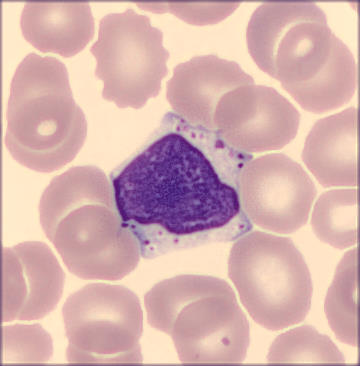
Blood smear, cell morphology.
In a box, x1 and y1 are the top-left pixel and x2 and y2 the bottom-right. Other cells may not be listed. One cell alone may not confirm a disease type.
Large granular lymphocyte: x1=107 y1=113 x2=246 y2=259